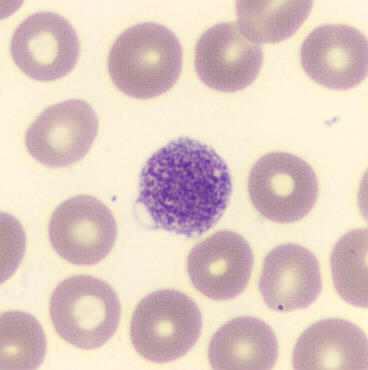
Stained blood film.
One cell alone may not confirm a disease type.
Giant platelet.